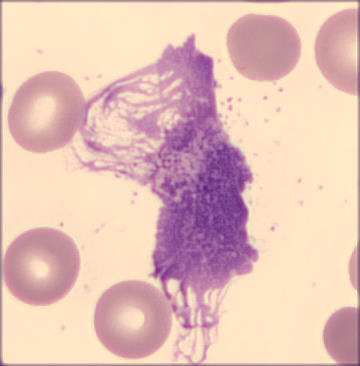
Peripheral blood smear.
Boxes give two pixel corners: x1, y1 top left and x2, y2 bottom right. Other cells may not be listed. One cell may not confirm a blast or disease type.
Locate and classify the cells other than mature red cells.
Lysed cell: x1=130 y1=56 x2=256 y2=361